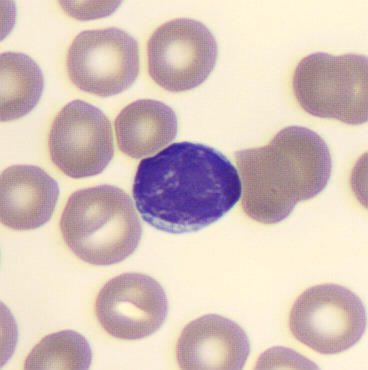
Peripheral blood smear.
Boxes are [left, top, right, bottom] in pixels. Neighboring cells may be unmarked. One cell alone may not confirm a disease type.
Chronic lymphocytic leukemia cell: [130, 137, 242, 236]